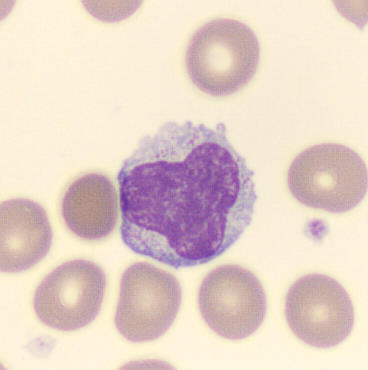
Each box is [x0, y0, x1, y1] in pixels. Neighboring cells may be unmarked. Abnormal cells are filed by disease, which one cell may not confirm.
Stained blood film.
Large granular lymphocyte: [114, 119, 258, 271]